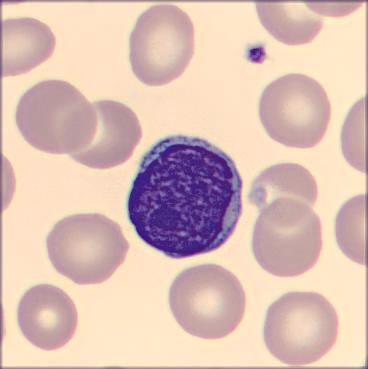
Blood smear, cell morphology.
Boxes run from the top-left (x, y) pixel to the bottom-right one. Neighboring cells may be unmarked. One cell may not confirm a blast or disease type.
Chronic lymphocytic leukemia cell: (126, 133) to (243, 260)